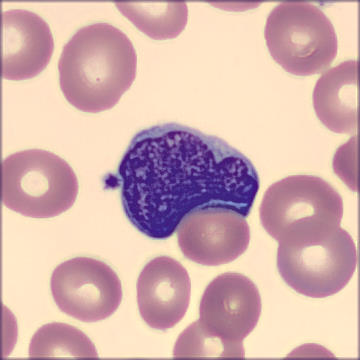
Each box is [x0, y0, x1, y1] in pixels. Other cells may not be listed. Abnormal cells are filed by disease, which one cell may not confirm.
Blood smear, cell morphology.
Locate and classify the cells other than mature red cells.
Undifferentiated blast: [117, 120, 260, 244]